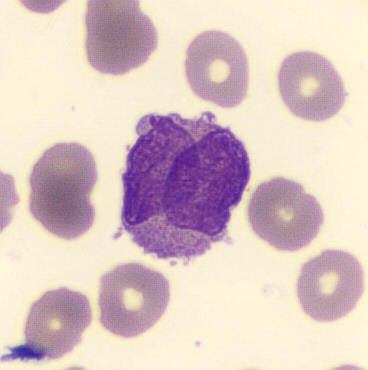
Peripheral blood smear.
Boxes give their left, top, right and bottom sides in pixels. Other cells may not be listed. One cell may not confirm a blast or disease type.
left=116, top=109, right=253, bottom=262: acute promyelocytic leukemia (AML-M3) cell